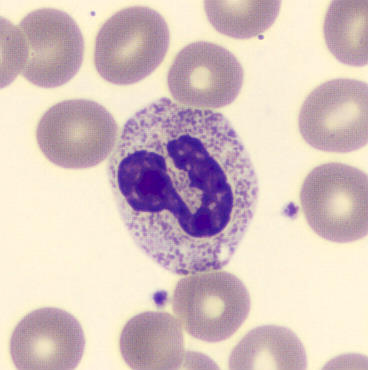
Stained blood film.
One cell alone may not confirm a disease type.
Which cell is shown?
Neutrophil.